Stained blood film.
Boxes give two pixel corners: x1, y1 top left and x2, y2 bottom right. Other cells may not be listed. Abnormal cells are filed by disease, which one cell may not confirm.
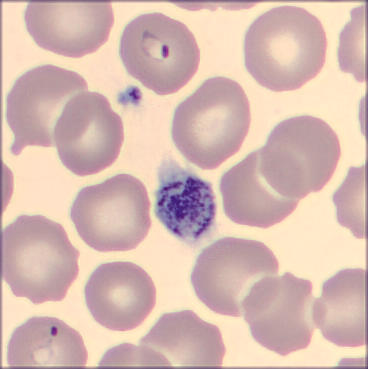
Giant platelet: x1=154 y1=165 x2=218 y2=245